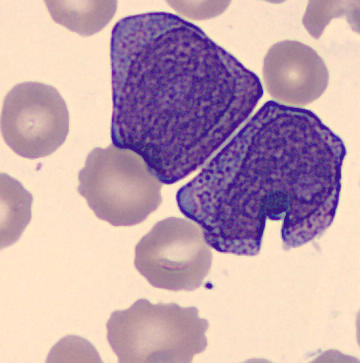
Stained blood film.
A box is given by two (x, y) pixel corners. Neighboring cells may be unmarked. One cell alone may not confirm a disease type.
Acute promyelocytic leukemia (AML-M3) cell: (110, 11)-(260, 181)
Acute promyelocytic leukemia (AML-M3) cell: (180, 100)-(345, 257)